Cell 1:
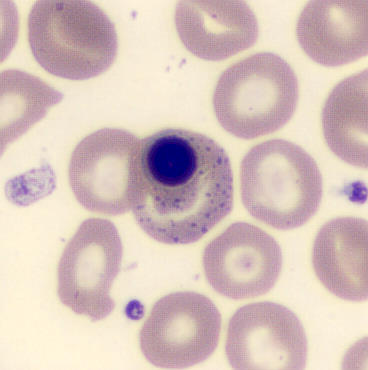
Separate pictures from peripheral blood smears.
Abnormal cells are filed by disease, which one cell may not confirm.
Erythroblast.
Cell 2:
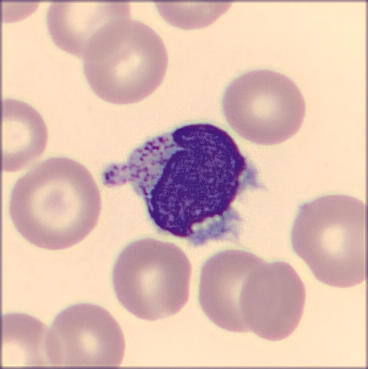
Large granular lymphocyte.
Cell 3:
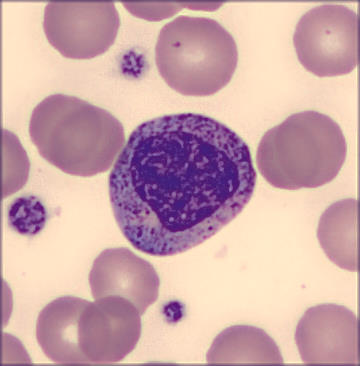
Myelocyte.